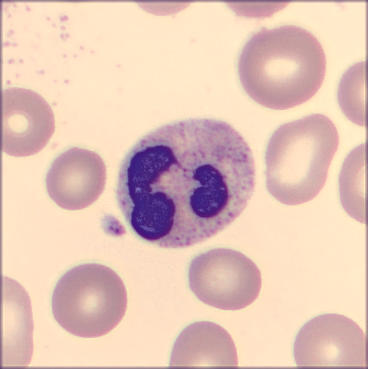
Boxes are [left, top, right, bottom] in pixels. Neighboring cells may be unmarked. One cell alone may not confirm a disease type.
Microscope photo of a blood film.
Neutrophil: [116, 116, 255, 250]